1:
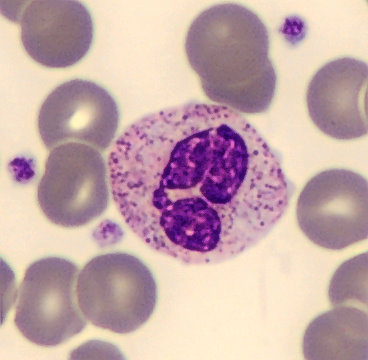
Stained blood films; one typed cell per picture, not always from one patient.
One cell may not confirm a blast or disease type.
Neutrophil.
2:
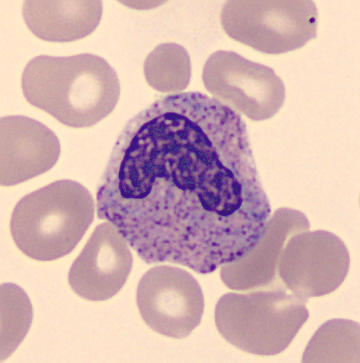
Metamyelocyte.
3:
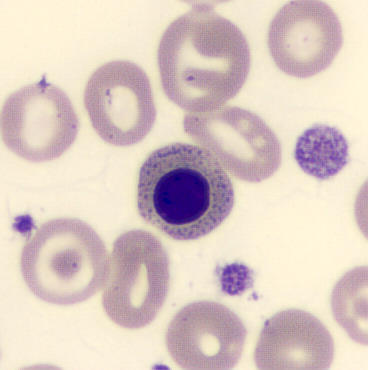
Erythroblast.